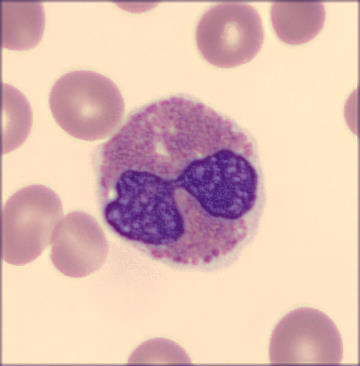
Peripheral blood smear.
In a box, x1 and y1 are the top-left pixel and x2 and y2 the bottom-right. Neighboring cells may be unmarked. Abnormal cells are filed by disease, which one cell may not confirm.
Eosinophil: x1=93 y1=95 x2=268 y2=274